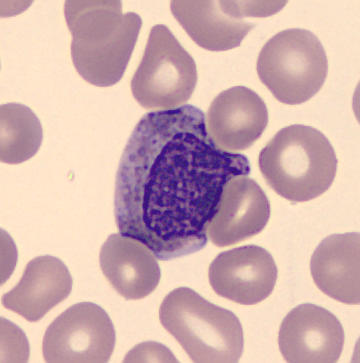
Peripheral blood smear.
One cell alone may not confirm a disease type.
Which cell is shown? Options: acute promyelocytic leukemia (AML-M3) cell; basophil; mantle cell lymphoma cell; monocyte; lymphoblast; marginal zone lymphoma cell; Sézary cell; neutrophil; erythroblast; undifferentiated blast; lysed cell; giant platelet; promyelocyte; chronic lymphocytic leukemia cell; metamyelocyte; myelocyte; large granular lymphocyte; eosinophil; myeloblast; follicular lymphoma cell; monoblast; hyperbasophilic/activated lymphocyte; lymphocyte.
Myelocyte.